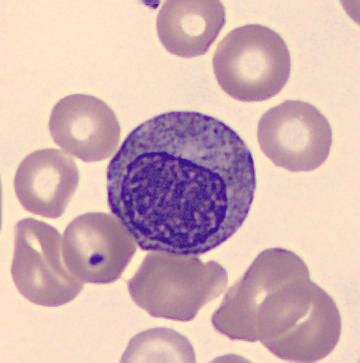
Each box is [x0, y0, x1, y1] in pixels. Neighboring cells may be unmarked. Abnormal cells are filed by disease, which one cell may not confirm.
Blood smear, cell morphology.
Myelocyte: [105, 109, 258, 258]